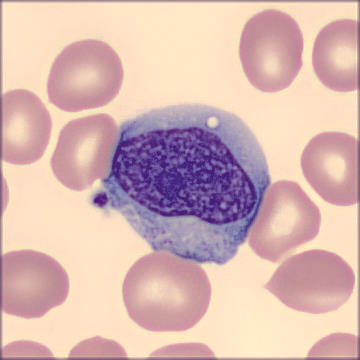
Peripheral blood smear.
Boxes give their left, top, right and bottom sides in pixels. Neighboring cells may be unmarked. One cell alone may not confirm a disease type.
left=98, top=101, right=272, bottom=268: hyperbasophilic/activated lymphocyte